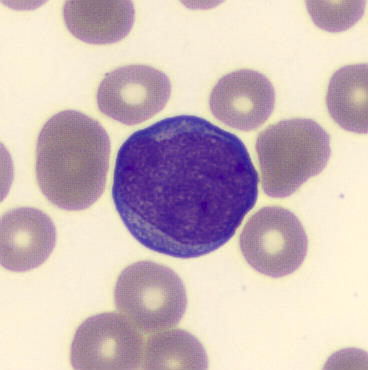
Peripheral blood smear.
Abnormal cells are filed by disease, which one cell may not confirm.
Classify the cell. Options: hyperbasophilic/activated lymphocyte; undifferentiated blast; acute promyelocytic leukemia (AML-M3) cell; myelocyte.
The cell is an undifferentiated blast.